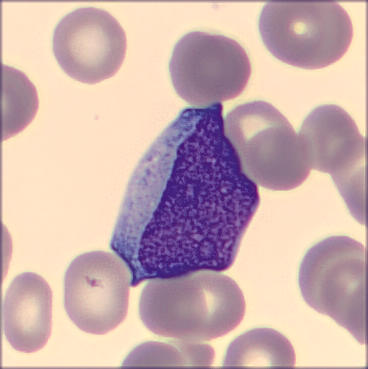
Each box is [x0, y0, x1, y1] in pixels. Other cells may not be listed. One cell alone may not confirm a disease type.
Blood smear, cell morphology.
Myeloblast: [108, 103, 259, 283]